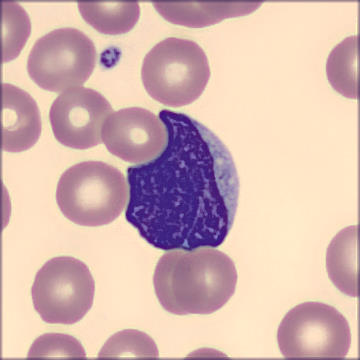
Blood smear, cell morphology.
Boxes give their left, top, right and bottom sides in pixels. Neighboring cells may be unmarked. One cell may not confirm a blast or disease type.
Undifferentiated blast: left=123, top=109, right=242, bottom=254